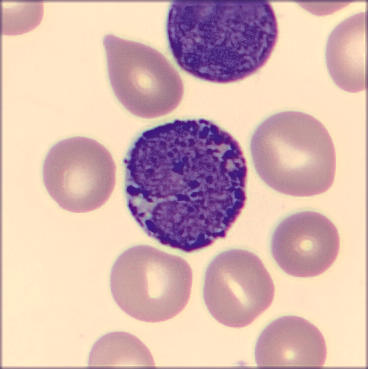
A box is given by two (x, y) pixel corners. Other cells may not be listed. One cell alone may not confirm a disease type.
Peripheral blood smear.
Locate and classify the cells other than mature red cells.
Basophil: (120, 116)-(249, 251)
Undifferentiated blast: (168, 0)-(279, 77)